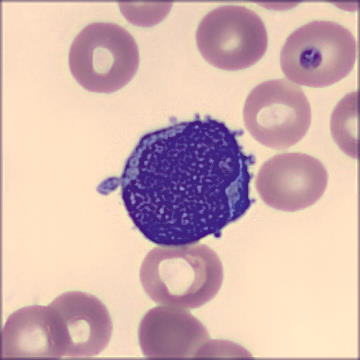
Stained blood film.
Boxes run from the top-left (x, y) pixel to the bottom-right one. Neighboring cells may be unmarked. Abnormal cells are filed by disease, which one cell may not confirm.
(120, 112) to (255, 248): undifferentiated blast